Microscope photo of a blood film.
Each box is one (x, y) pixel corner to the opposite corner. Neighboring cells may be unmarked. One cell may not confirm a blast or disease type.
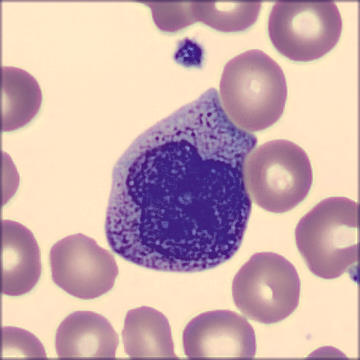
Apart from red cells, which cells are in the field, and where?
Acute promyelocytic leukemia (AML-M3) cell: (103, 93) to (259, 274)